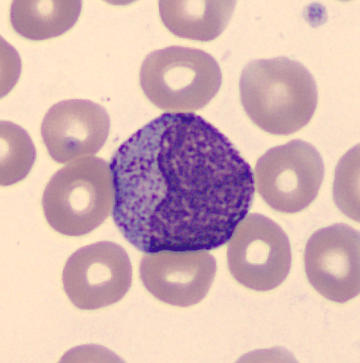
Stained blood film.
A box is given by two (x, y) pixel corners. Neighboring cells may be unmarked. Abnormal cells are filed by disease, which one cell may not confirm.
(107, 110)-(255, 256): myelocyte